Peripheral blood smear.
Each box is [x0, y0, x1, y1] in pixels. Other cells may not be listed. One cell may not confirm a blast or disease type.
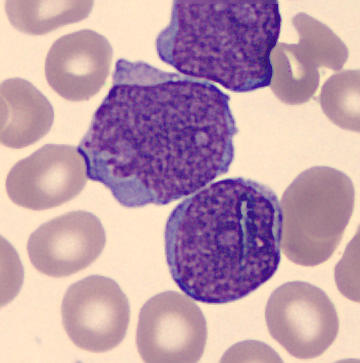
Lymphoblast: [77, 58, 237, 208]
Lymphoblast: [162, 177, 283, 306]